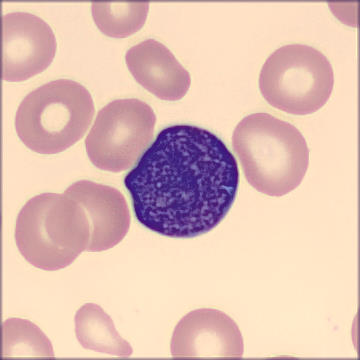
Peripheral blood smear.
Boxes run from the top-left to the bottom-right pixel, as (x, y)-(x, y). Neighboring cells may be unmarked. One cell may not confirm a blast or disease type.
(124, 121)-(240, 240): undifferentiated blast